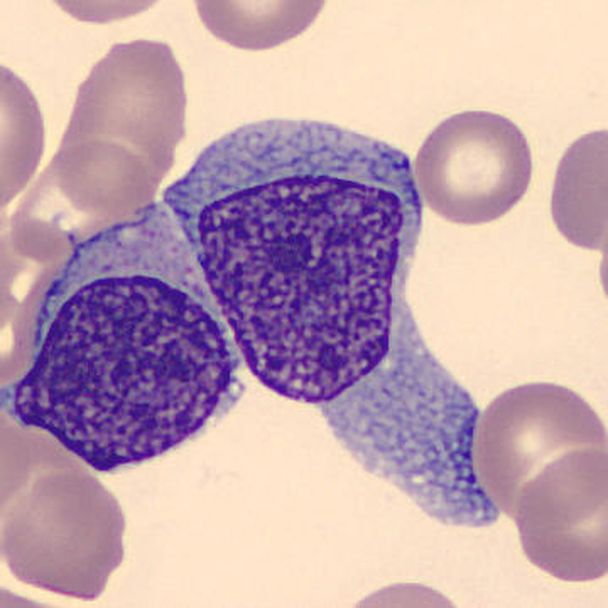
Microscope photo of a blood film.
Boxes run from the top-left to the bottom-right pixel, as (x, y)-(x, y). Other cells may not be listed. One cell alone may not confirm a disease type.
(6, 210)-(248, 472): monoblast
(208, 112)-(555, 466): monoblast